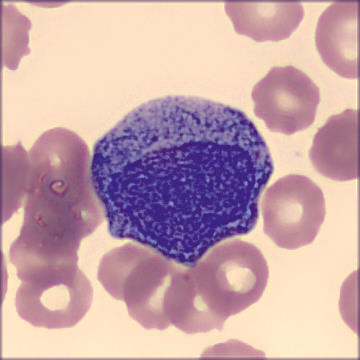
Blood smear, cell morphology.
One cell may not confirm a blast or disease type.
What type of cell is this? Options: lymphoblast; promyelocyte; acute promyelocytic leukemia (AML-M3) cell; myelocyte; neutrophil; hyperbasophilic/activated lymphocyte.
This is a promyelocyte.